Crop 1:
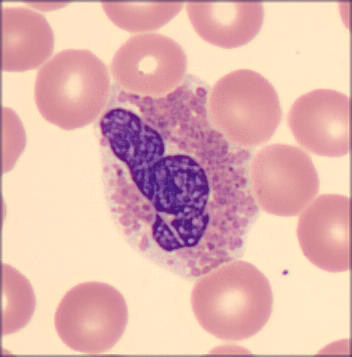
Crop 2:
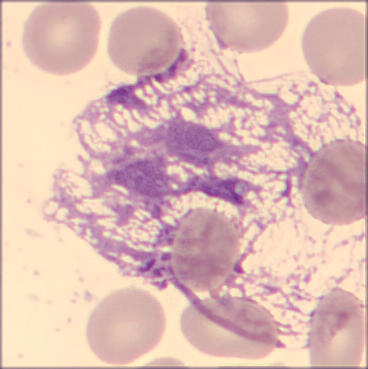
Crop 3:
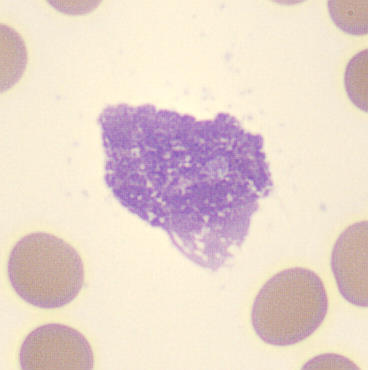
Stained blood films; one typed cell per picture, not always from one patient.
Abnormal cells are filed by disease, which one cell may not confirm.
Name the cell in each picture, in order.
Crop 1: eosinophil
Crop 2: lysed cell
Crop 3: lysed cell